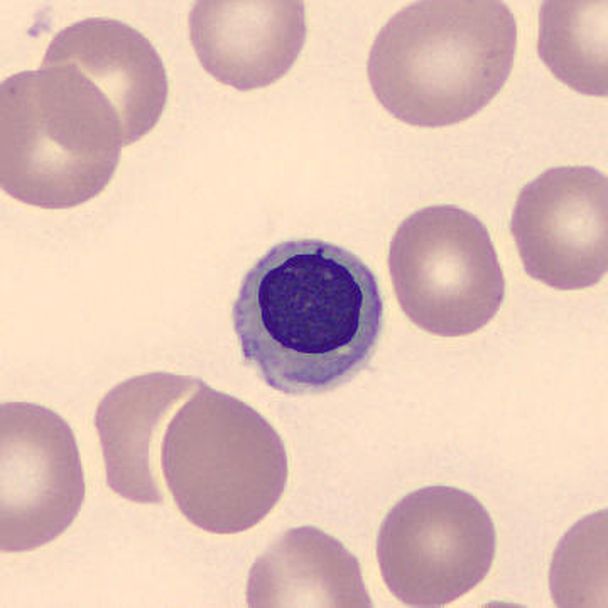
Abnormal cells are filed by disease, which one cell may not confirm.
Microscope photo of a blood film.
Erythroblast.